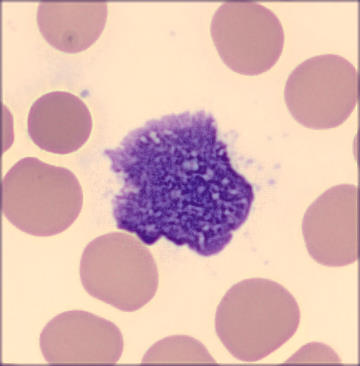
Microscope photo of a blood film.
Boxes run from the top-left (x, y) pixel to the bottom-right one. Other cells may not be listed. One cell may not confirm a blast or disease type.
Lysed cell: (103, 106) to (254, 256)